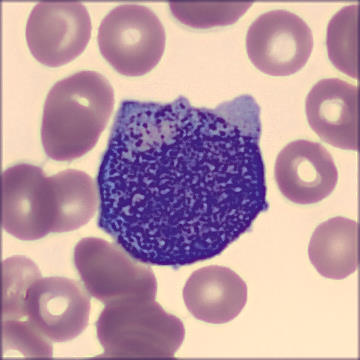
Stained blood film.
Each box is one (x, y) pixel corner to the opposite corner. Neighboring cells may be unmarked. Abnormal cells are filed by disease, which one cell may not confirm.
Promyelocyte: (92, 94) to (270, 269)